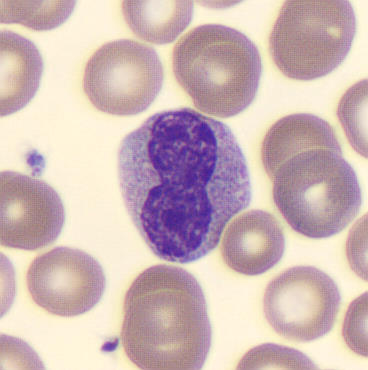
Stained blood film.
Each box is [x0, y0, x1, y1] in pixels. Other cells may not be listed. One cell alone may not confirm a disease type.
[115, 106, 255, 266]: metamyelocyte